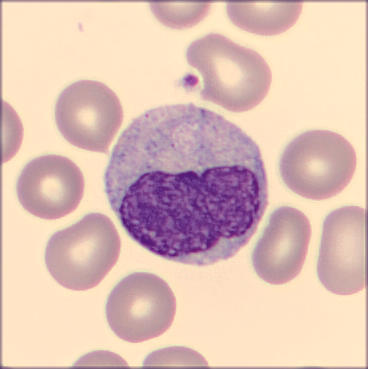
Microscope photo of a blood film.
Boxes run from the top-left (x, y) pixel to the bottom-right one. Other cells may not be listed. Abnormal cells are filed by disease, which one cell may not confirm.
(103, 104) to (270, 268): monocyte